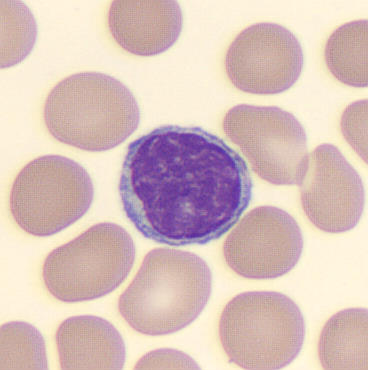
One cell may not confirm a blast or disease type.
Blood smear, cell morphology.
Classified as a mantle cell lymphoma cell.